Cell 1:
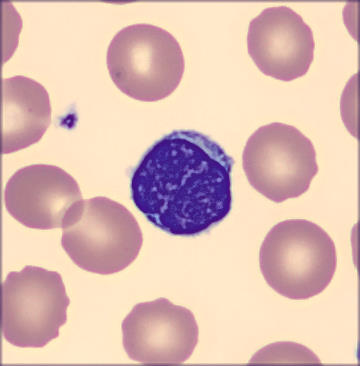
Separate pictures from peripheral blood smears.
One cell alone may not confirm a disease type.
Follicular lymphoma cell.
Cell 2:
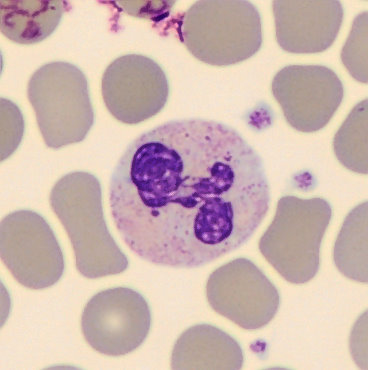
Neutrophil.
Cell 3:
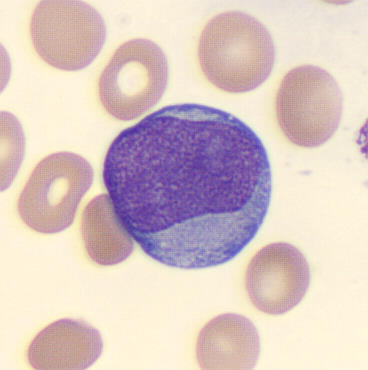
Myeloblast.